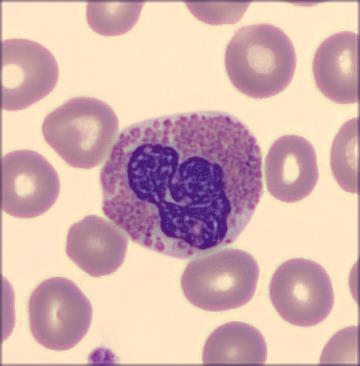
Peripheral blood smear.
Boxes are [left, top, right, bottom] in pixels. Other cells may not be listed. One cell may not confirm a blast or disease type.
[98, 108, 264, 260]: eosinophil